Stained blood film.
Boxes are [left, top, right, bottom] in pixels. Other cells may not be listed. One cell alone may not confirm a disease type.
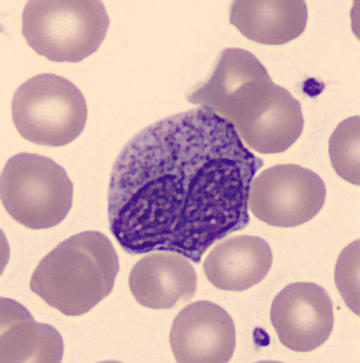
[104, 107, 255, 264]: metamyelocyte